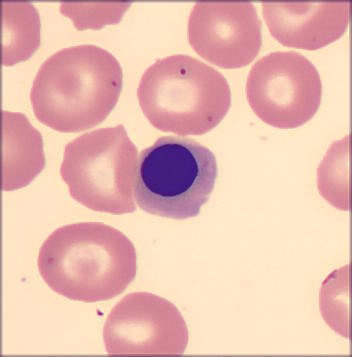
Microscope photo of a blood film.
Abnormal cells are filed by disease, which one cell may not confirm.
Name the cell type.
The cell is an erythroblast.